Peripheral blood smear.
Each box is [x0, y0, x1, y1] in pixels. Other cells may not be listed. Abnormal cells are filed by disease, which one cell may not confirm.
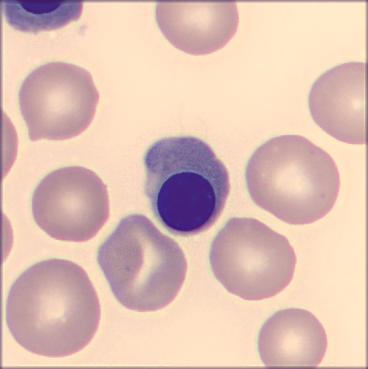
[142, 134, 229, 234]: erythroblast